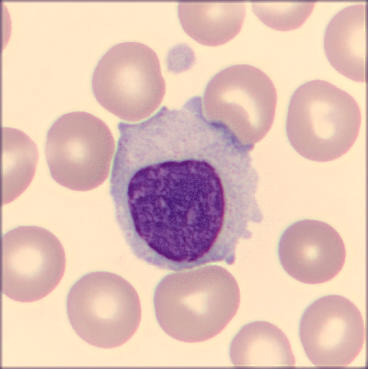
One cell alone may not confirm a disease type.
Stained blood film.
Hyperbasophilic/activated lymphocyte.